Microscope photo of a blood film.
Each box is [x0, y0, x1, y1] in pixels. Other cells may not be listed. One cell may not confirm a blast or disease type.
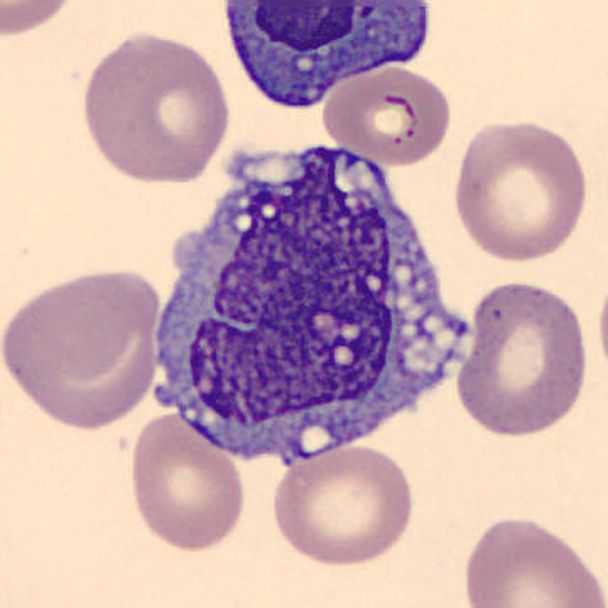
[155, 144, 461, 467]: monocyte